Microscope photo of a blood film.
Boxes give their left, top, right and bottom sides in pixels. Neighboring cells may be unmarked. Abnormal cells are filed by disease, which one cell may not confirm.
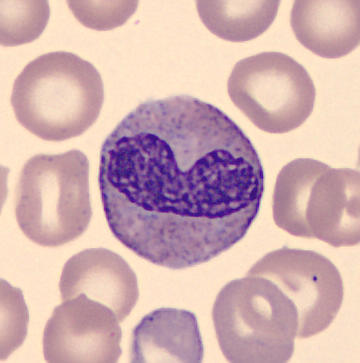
left=94, top=94, right=267, bottom=272: metamyelocyte